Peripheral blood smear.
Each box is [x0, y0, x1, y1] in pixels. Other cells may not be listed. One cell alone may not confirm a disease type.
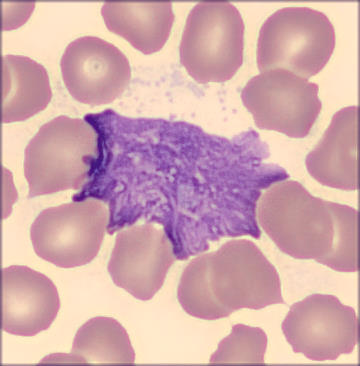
Lysed cell: [78, 114, 273, 260]